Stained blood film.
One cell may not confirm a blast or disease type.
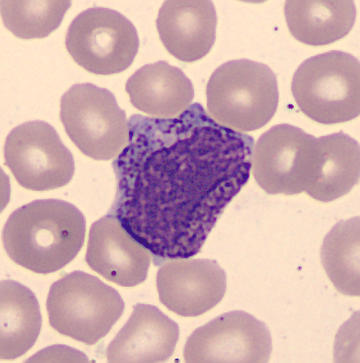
Large granular lymphocyte.